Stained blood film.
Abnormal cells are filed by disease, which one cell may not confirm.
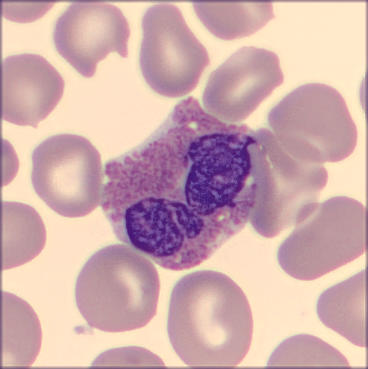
Cell type: eosinophil.